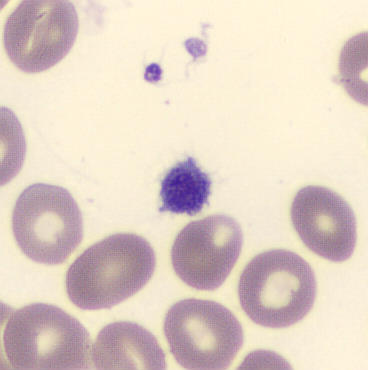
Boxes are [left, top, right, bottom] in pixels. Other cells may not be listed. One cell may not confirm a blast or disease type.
Blood smear, cell morphology.
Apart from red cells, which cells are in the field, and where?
Giant platelet: [140, 140, 234, 219]